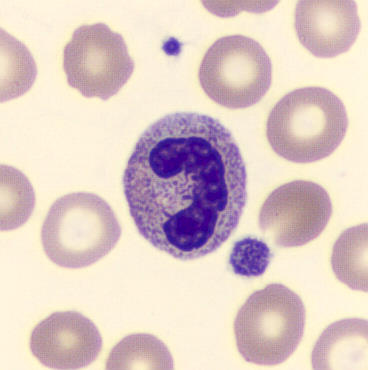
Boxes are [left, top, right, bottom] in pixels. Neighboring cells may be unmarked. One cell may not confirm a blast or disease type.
Blood smear, cell morphology.
Neutrophil: [121, 108, 250, 260]